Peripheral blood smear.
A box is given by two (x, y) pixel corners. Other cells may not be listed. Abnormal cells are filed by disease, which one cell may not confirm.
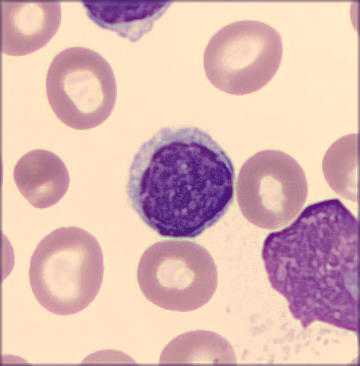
Chronic lymphocytic leukemia cell: (127, 124)-(234, 239)
Lysed cell: (267, 197)-(360, 306)